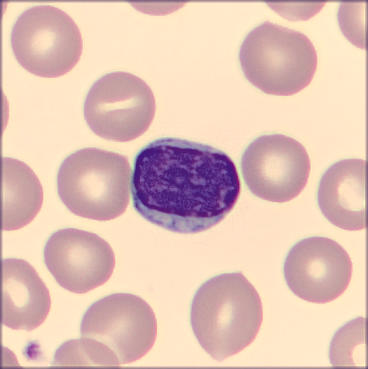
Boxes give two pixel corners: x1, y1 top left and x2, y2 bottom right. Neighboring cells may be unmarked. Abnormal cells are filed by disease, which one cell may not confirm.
Peripheral blood smear.
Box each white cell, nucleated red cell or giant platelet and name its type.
Chronic lymphocytic leukemia cell: x1=128 y1=134 x2=240 y2=236